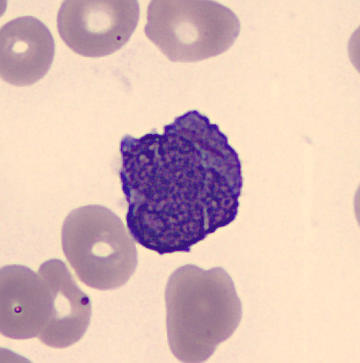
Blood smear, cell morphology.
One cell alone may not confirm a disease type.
This is an acute promyelocytic leukemia (AML-M3) cell.